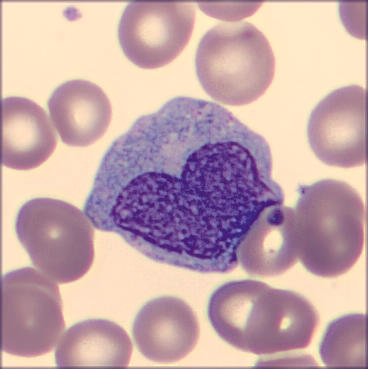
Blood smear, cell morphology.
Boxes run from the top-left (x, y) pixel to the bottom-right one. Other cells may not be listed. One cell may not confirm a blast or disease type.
Monocyte: (81, 95) to (284, 277)